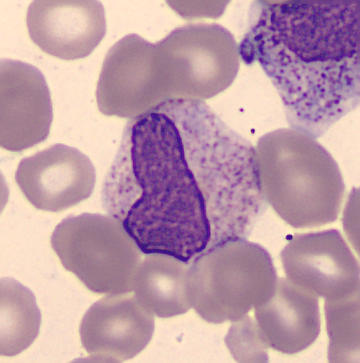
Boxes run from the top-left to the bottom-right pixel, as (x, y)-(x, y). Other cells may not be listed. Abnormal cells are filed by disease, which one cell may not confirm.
Blood smear, cell morphology.
Metamyelocyte: (101, 95)-(263, 264)